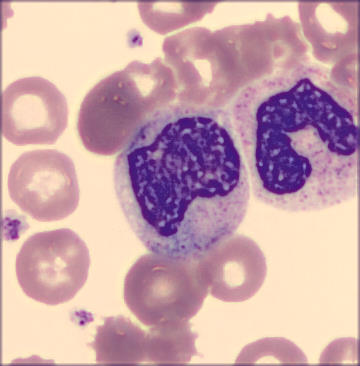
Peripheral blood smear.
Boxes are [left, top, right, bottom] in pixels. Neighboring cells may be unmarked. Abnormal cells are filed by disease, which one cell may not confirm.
Metamyelocyte: [112, 104, 250, 259]
Metamyelocyte: [233, 64, 359, 215]